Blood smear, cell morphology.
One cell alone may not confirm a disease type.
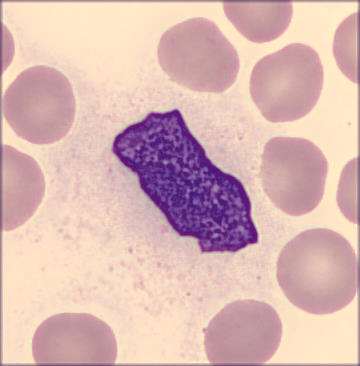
Lysed cell.